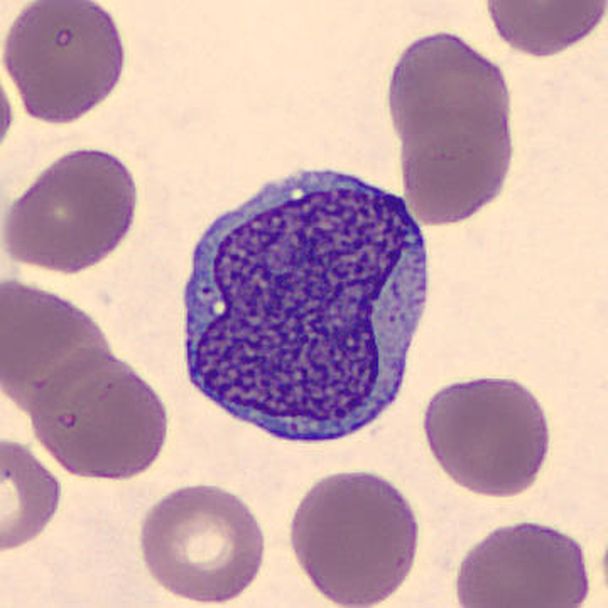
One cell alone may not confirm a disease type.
Microscope photo of a blood film.
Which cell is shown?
Myeloblast.